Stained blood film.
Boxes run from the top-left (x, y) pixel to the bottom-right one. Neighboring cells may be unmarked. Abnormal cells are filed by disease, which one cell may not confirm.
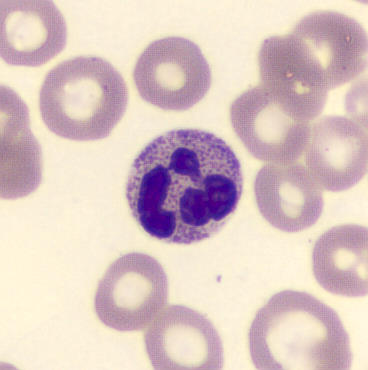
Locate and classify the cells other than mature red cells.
Neutrophil: (125, 125) to (244, 247)